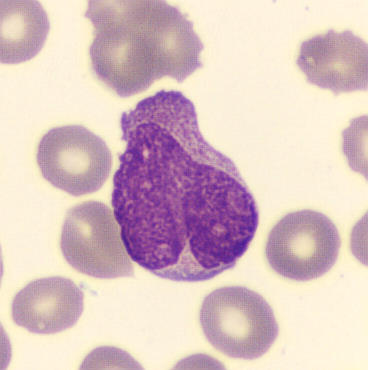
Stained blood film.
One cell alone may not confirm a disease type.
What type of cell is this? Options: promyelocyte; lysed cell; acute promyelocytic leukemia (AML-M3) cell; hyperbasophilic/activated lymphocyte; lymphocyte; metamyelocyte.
Acute promyelocytic leukemia (AML-M3) cell.